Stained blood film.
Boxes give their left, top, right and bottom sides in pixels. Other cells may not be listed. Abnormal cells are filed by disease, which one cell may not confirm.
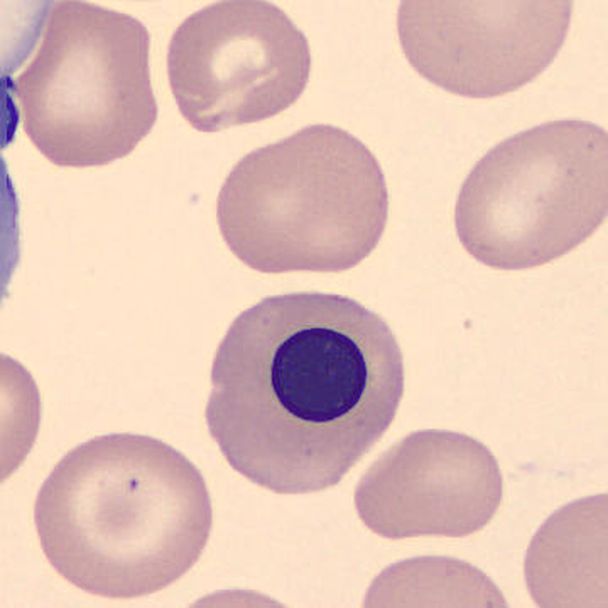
left=207, top=287, right=405, bottom=492: erythroblast